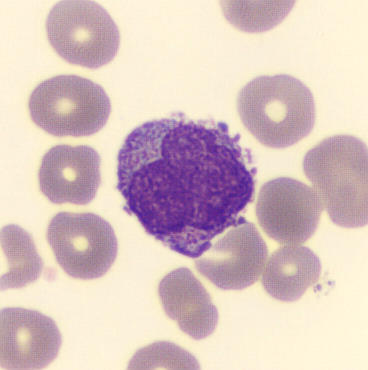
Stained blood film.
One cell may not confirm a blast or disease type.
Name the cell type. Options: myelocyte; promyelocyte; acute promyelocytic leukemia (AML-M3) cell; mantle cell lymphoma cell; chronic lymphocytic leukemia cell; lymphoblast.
Acute promyelocytic leukemia (AML-M3) cell.